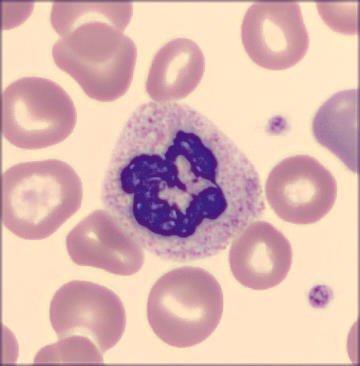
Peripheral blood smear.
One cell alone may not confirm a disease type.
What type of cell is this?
Neutrophil.